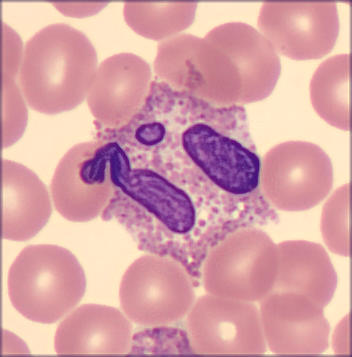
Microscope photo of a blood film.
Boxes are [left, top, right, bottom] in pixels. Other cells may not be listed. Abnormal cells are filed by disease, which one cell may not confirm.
[101, 79, 266, 284]: eosinophil
[108, 326, 203, 356]: eosinophil